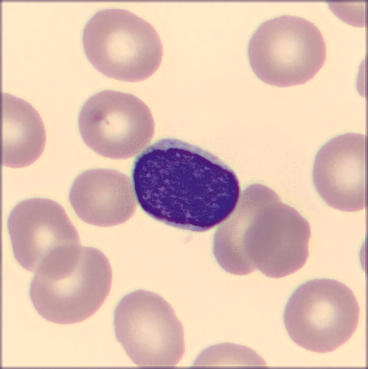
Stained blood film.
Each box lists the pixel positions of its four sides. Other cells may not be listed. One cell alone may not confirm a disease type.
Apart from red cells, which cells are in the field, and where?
Chronic lymphocytic leukemia cell: left=129, top=135, right=240, bottom=231